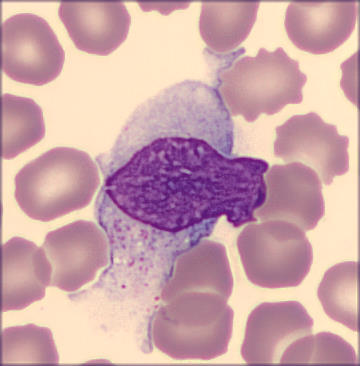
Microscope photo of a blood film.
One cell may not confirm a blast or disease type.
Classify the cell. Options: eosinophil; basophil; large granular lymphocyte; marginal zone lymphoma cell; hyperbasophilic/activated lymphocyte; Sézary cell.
The cell is a large granular lymphocyte.